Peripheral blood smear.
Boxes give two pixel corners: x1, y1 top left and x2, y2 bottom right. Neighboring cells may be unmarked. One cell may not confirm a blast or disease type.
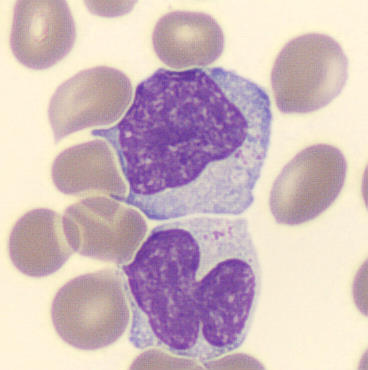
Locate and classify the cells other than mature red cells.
Large granular lymphocyte: x1=112 y1=60 x2=276 y2=221
Large granular lymphocyte: x1=122 y1=215 x2=266 y2=363